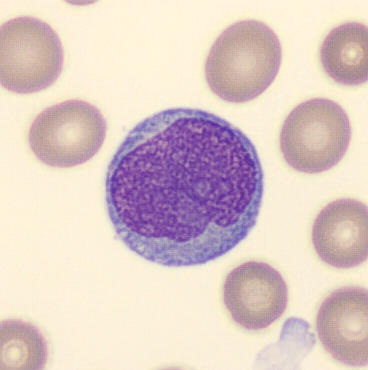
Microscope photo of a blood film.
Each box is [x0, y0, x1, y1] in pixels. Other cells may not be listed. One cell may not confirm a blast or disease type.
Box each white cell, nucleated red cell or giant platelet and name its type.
Monoblast: [102, 105, 268, 269]